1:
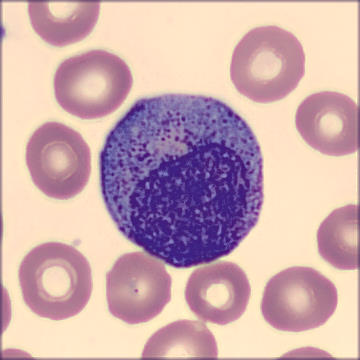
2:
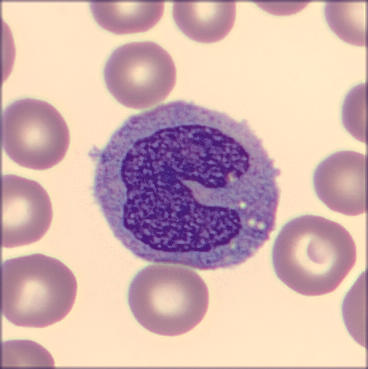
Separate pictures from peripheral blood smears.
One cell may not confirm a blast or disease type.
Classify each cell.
1: promyelocyte
2: monocyte